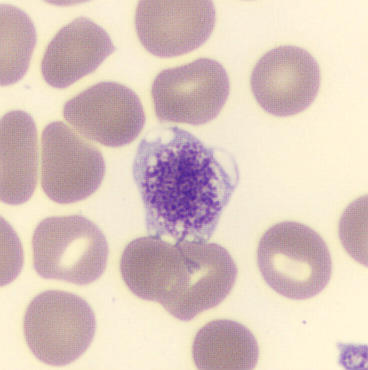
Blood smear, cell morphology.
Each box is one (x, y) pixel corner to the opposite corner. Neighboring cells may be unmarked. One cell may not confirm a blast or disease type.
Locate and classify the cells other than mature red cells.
Giant platelet: (131, 124) to (238, 244)